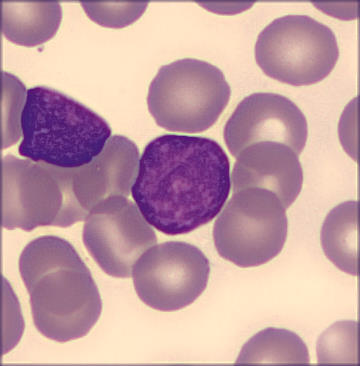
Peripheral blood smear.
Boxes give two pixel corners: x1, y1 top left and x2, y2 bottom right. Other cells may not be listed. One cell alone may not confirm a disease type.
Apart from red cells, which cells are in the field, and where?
Follicular lymphoma cell: x1=16 y1=85 x2=111 y2=168
Follicular lymphoma cell: x1=132 y1=133 x2=230 y2=234